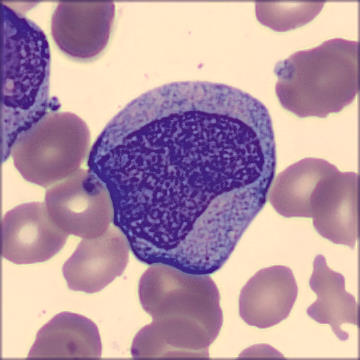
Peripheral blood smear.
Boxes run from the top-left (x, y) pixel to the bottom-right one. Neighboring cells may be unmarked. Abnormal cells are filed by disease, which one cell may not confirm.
(86, 77) to (279, 275): acute promyelocytic leukemia (AML-M3) cell